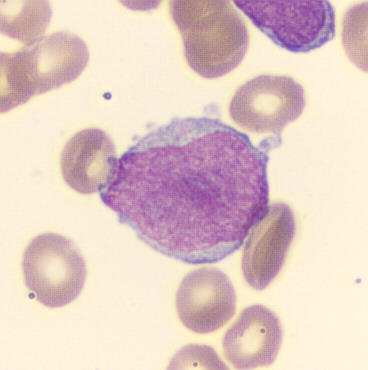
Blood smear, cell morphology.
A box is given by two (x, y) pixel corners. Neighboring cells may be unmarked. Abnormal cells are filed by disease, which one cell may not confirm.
Acute promyelocytic leukemia (AML-M3) cell: (98, 113)-(274, 267)